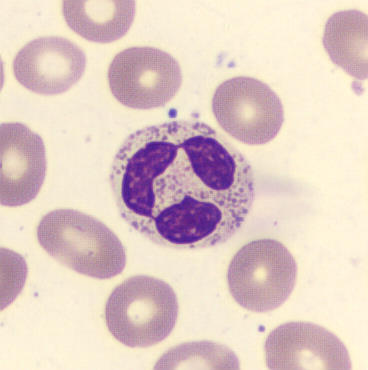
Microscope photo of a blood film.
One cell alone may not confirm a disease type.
This is a neutrophil.